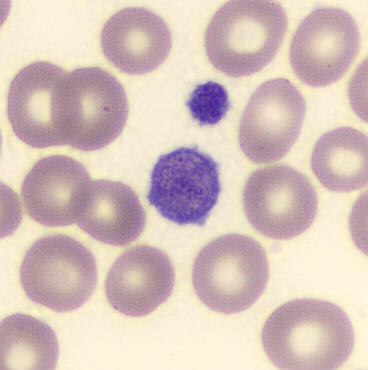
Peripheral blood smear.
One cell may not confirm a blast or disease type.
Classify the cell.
Giant platelet.